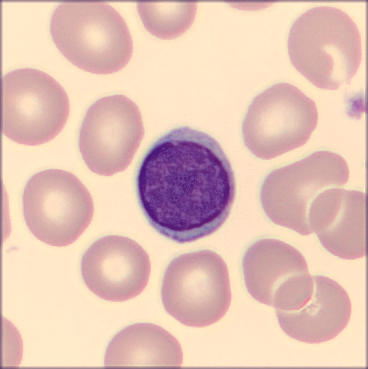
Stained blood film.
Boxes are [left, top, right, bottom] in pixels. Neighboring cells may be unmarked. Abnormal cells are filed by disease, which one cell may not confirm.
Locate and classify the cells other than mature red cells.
Lymphocyte: [134, 124, 235, 243]